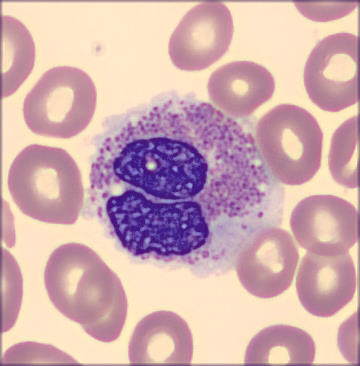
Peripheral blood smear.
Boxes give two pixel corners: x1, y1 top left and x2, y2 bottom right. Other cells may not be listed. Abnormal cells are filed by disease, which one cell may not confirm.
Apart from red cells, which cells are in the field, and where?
Eosinophil: x1=87 y1=89 x2=276 y2=281